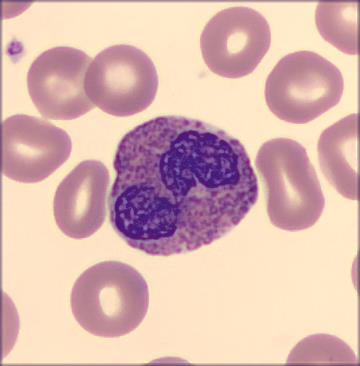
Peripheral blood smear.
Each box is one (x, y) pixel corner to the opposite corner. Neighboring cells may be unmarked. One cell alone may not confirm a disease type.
Eosinophil: (107, 113) to (259, 259)